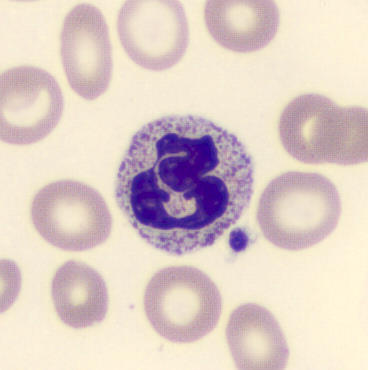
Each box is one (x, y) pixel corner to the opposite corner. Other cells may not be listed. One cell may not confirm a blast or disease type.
Stained blood film.
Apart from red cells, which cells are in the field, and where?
Neutrophil: (112, 108) to (255, 257)